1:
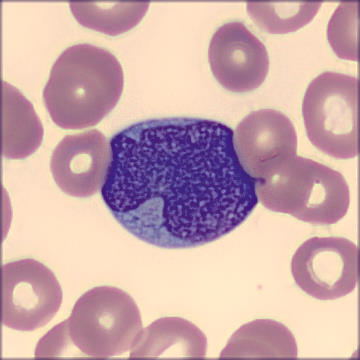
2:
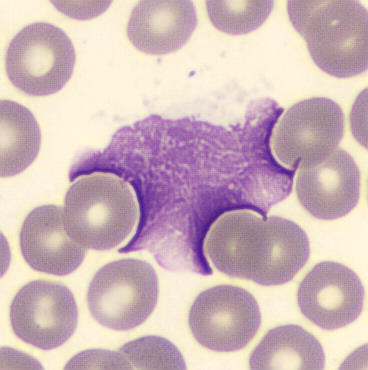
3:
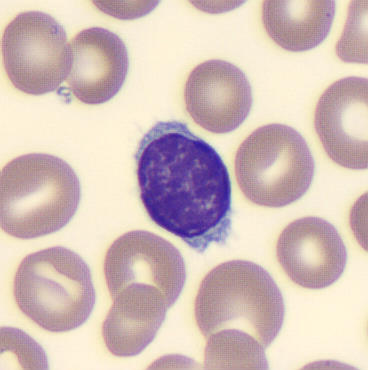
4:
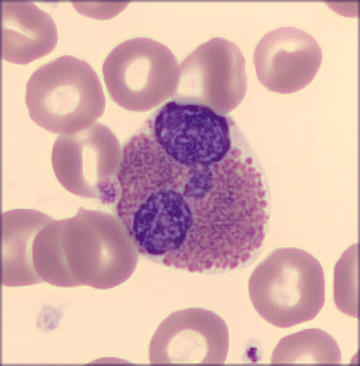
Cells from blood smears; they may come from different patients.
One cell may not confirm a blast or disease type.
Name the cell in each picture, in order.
1: myeloblast
2: lysed cell
3: chronic lymphocytic leukemia cell
4: eosinophil